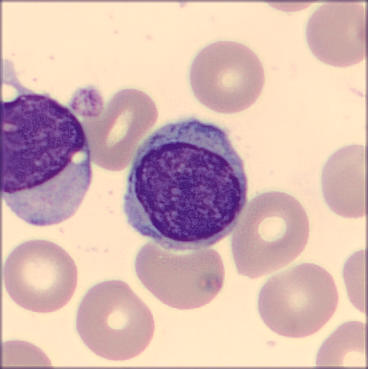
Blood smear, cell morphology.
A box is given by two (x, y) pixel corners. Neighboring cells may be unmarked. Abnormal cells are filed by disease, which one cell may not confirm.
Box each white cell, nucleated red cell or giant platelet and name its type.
Chronic lymphocytic leukemia cell: (1, 88)-(92, 227)
Chronic lymphocytic leukemia cell: (124, 117)-(248, 250)